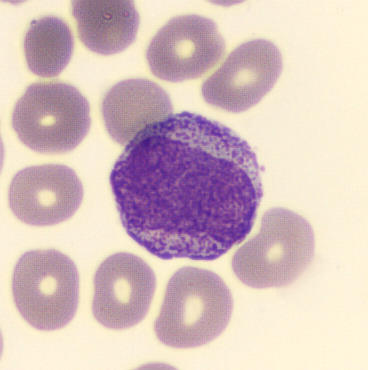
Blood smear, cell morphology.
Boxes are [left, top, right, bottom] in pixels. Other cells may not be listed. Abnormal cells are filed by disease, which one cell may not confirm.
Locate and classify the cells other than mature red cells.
Acute promyelocytic leukemia (AML-M3) cell or myelocyte (labeled differently on repeated readings): [108, 111, 265, 262]